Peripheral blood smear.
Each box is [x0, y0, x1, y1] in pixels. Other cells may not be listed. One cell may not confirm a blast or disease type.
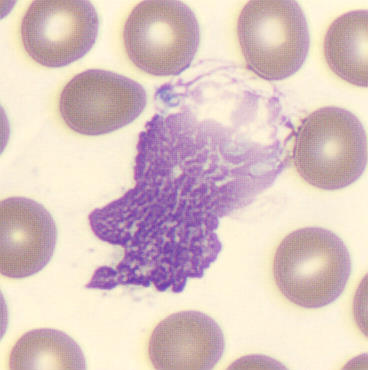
Lysed cell: [90, 57, 294, 297]